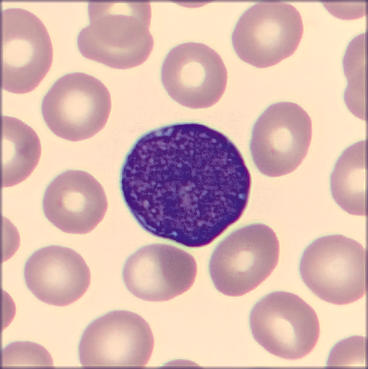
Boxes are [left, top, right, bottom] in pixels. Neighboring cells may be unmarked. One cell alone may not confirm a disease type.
Blood smear, cell morphology.
Lymphoblast: [118, 119, 252, 248]